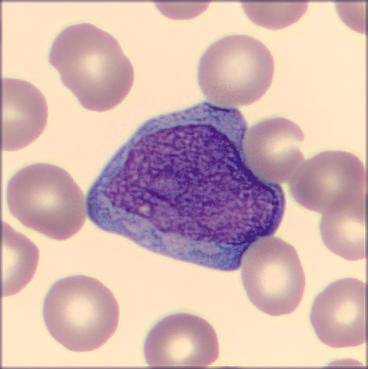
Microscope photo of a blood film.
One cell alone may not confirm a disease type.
Classified as a myeloblast.